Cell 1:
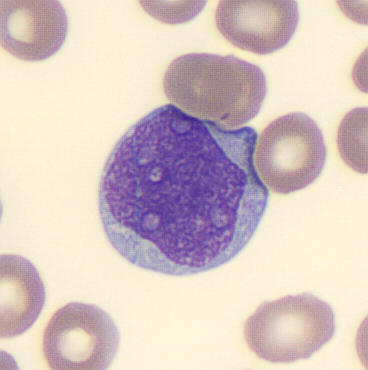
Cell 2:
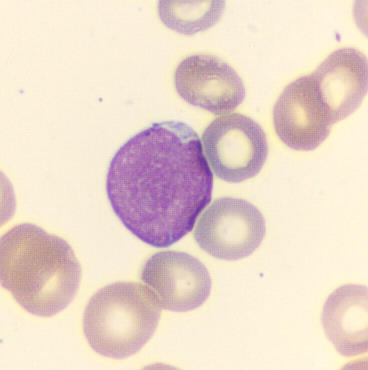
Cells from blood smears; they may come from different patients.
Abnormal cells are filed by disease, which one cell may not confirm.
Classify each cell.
Cell 1: myeloblast
Cell 2: lymphoblast